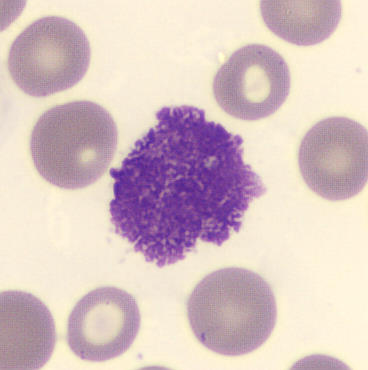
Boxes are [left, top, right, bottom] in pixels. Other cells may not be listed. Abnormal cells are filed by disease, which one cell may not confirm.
Peripheral blood smear.
Lysed cell: [106, 103, 264, 268]